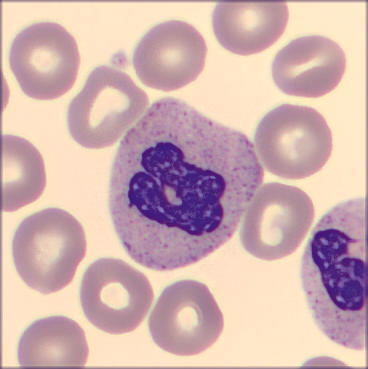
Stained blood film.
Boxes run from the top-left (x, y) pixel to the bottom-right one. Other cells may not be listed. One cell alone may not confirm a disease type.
(104, 99) to (261, 272): neutrophil